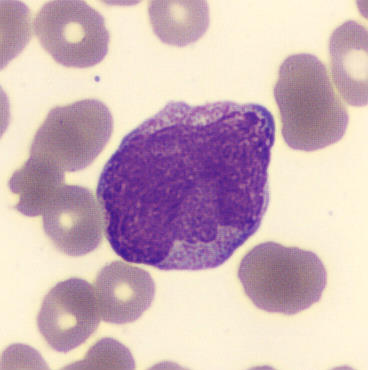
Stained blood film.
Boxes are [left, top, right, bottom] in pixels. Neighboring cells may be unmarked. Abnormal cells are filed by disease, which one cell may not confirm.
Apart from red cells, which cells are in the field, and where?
Acute promyelocytic leukemia (AML-M3) cell: [94, 97, 278, 274]